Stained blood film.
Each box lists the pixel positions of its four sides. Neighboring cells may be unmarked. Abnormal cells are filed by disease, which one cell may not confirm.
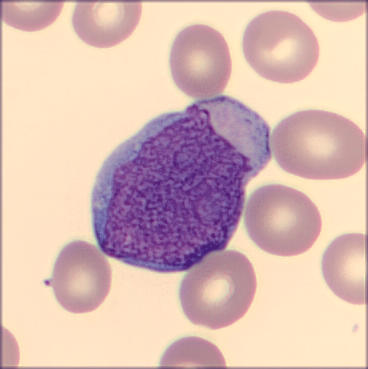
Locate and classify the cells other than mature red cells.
Myeloblast: left=89, top=97, right=269, bottom=277